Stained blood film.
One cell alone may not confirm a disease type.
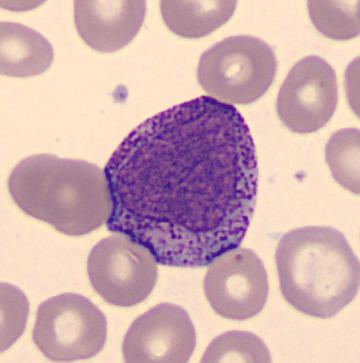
Promyelocyte.